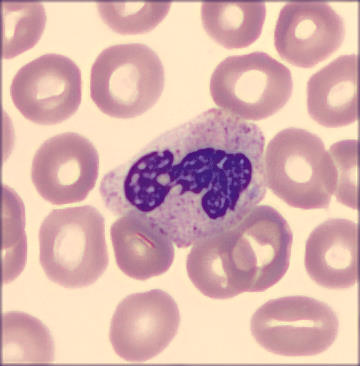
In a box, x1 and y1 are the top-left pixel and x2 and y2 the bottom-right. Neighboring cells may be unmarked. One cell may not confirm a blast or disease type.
Stained blood film.
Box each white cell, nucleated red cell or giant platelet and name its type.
Neutrophil: x1=100 y1=105 x2=269 y2=249